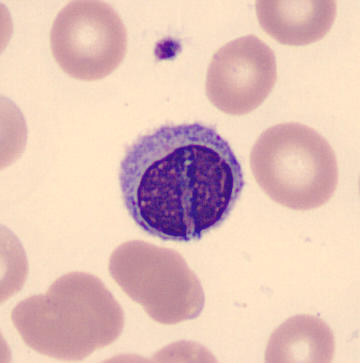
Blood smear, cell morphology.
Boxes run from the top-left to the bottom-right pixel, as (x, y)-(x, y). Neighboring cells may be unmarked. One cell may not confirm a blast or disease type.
Marginal zone lymphoma cell: (117, 120)-(244, 244)